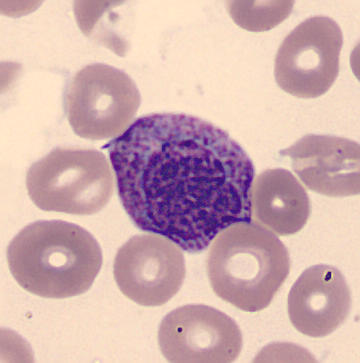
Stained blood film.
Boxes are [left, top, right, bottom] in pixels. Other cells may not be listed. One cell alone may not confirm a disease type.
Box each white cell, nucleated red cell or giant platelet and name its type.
Myelocyte: [103, 107, 254, 253]